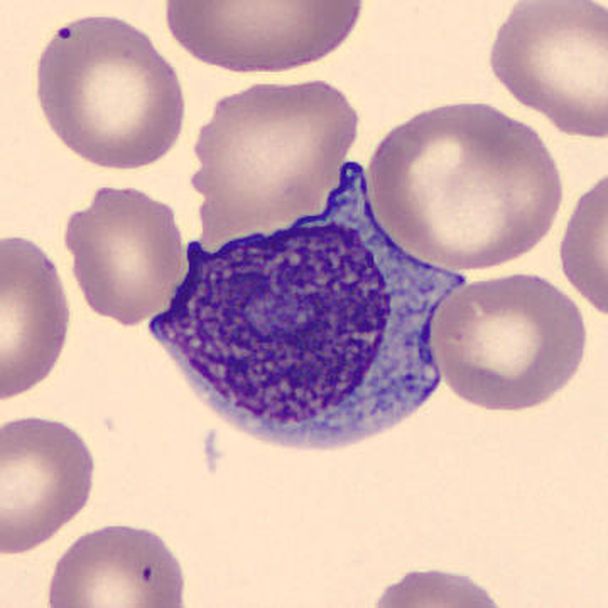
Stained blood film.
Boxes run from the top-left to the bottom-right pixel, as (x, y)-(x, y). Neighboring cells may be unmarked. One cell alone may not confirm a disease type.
Myeloblast: (148, 169)-(462, 453)